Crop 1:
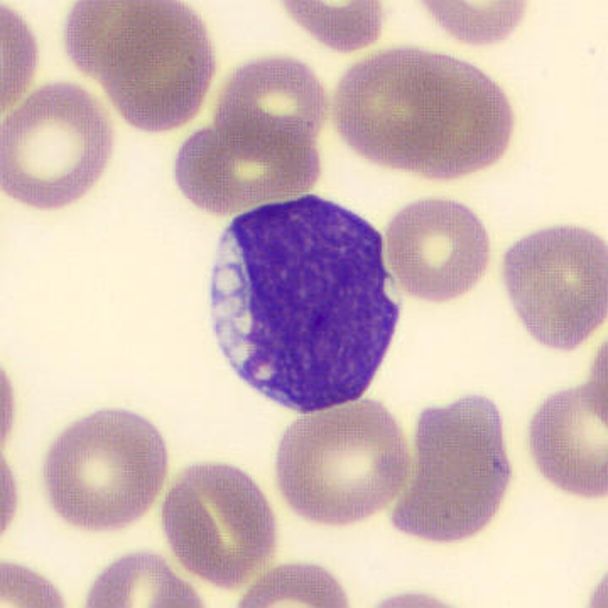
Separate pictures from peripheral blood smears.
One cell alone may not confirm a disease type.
Myeloblast.
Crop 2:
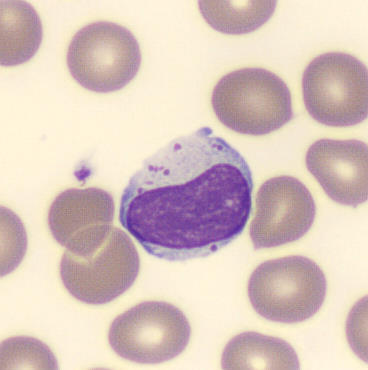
Large granular lymphocyte.
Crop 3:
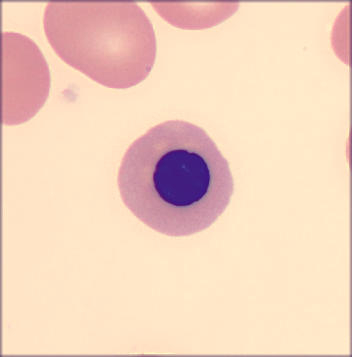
Erythroblast.
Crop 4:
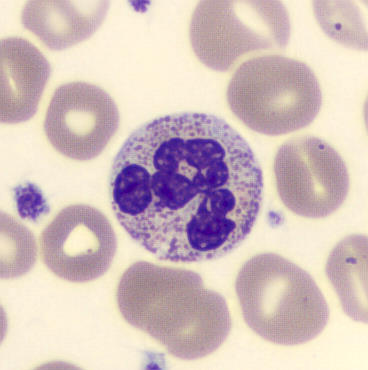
Neutrophil.
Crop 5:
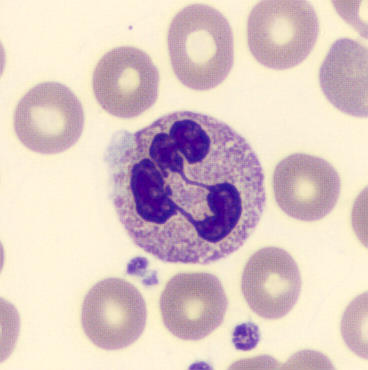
Neutrophil.
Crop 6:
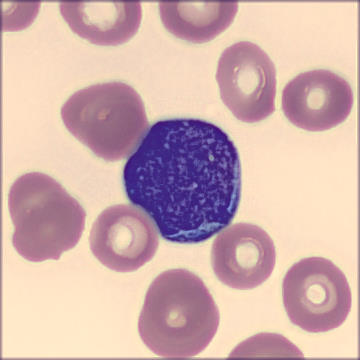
Undifferentiated blast.